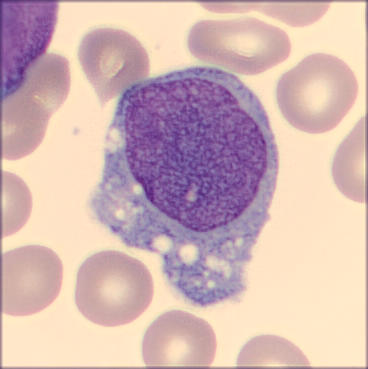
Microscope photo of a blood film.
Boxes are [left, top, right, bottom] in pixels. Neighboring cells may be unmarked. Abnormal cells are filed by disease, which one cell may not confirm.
Monoblast: [1, 1, 60, 107]
Monoblast: [89, 57, 282, 312]